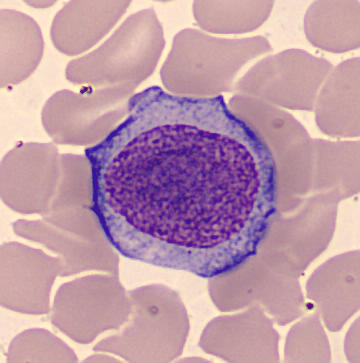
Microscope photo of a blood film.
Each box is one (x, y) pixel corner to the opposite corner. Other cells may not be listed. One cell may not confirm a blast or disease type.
(84, 83) to (279, 280): monoblast